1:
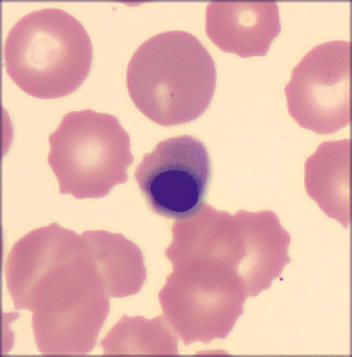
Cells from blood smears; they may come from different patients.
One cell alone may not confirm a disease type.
Erythroblast.
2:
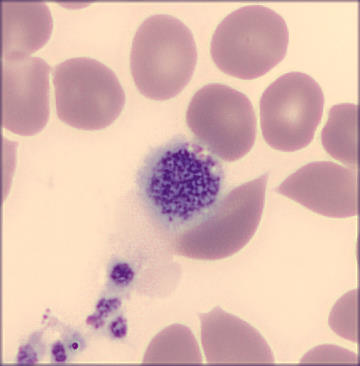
Giant platelet.
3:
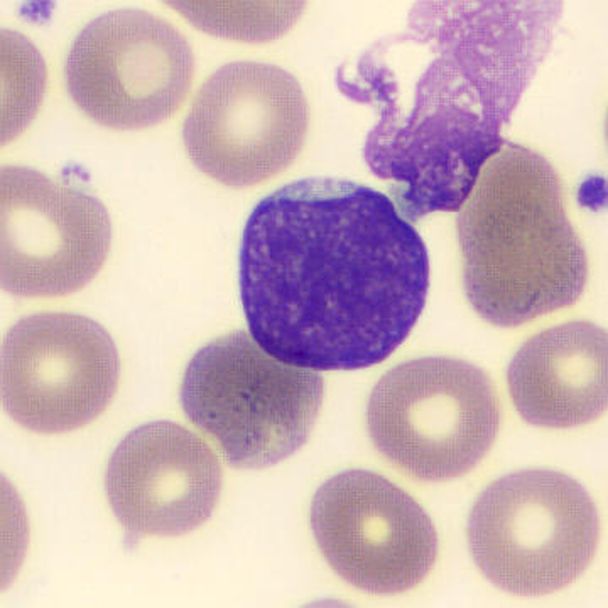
Undifferentiated blast.
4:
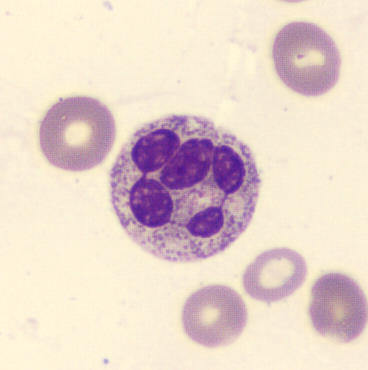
Neutrophil.
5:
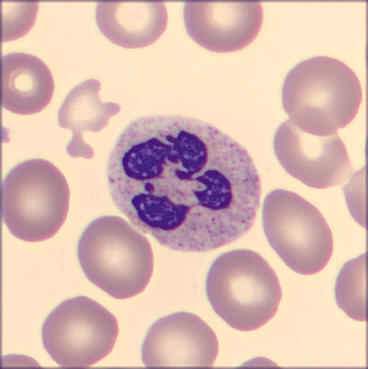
Neutrophil.
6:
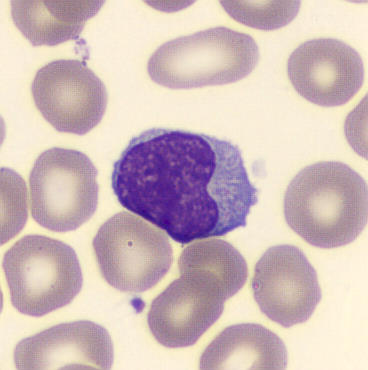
Lymphocyte.
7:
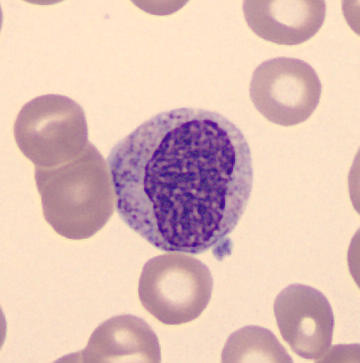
Myelocyte.
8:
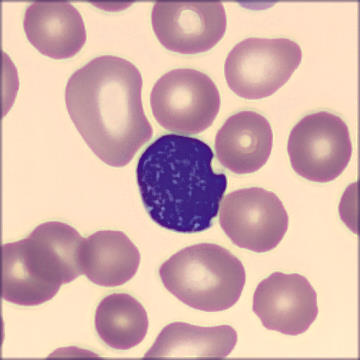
Lymphoblast.